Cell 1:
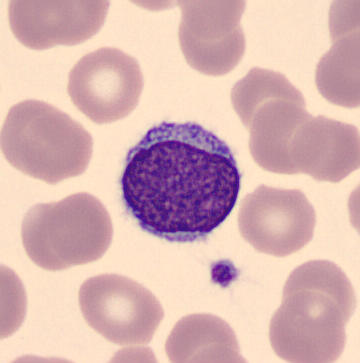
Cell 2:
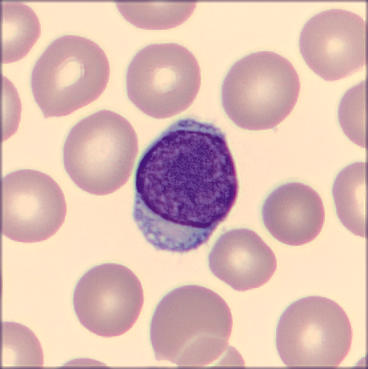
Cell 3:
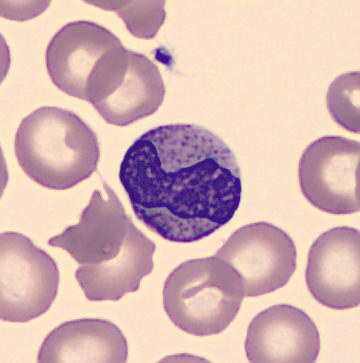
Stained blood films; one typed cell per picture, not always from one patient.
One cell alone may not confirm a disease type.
Cell 1: marginal zone lymphoma cell
Cell 2: chronic lymphocytic leukemia cell
Cell 3: metamyelocyte